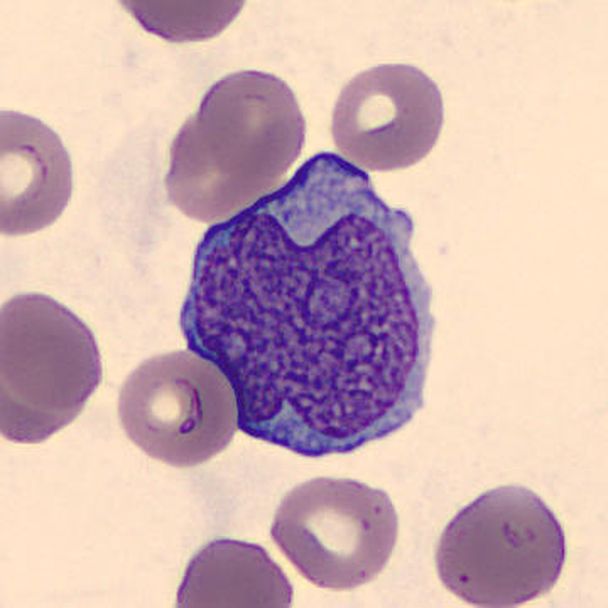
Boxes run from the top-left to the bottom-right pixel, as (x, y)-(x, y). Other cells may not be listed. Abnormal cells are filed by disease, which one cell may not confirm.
Stained blood film.
Myeloblast: (179, 149)-(439, 461)